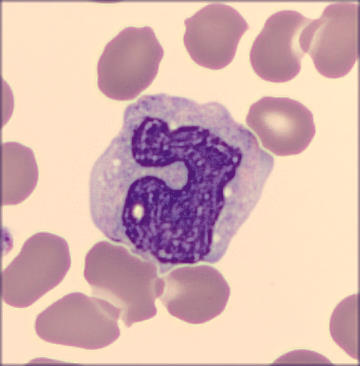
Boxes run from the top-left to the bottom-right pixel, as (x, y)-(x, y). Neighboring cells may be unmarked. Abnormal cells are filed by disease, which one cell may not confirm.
Blood smear, cell morphology.
Monocyte: (87, 90)-(270, 269)